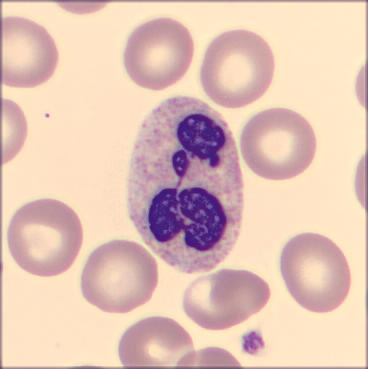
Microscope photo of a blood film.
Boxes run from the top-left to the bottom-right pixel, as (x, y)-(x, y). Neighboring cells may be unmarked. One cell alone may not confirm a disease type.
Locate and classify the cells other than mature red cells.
Neutrophil: (124, 98)-(246, 274)